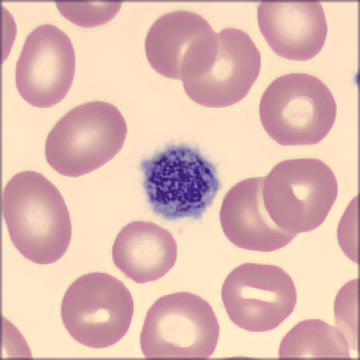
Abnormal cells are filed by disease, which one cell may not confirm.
Peripheral blood smear.
This is a giant platelet.